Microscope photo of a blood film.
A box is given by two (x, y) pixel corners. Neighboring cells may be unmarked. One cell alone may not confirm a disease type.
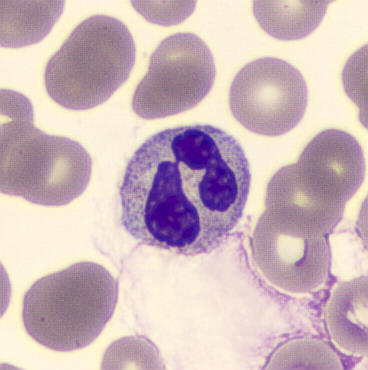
Neutrophil: (111, 122)-(253, 261)